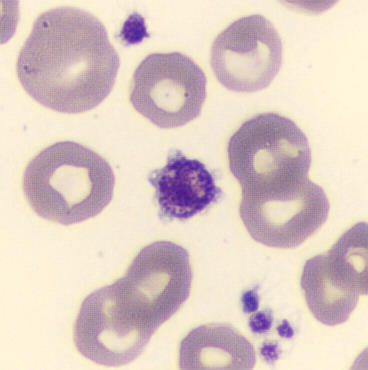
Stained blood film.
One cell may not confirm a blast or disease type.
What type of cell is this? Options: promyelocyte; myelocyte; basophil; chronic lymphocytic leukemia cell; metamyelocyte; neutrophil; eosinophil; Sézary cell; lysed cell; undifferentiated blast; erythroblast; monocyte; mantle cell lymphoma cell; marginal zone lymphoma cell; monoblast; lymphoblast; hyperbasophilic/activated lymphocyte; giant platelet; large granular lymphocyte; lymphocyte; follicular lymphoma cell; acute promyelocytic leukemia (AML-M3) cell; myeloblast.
Giant platelet.